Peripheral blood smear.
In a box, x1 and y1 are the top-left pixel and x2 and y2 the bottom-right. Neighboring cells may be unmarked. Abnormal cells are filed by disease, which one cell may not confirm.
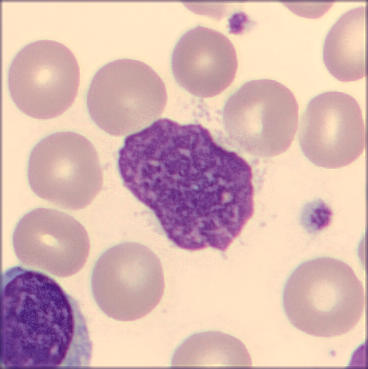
Marginal zone lymphoma cell: x1=0 y1=259 x2=118 y2=356
Lysed cell: x1=114 y1=114 x2=256 y2=253